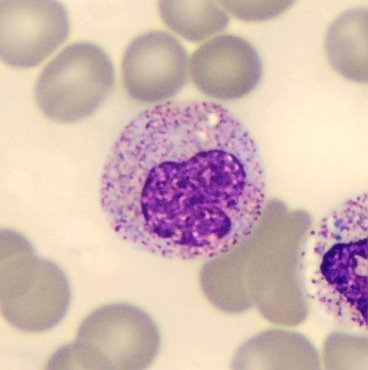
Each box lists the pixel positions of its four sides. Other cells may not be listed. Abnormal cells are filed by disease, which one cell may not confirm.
Blood smear, cell morphology.
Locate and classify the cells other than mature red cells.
Neutrophil: left=96, top=96, right=269, bottom=262
Neutrophil: left=303, top=184, right=368, bottom=335